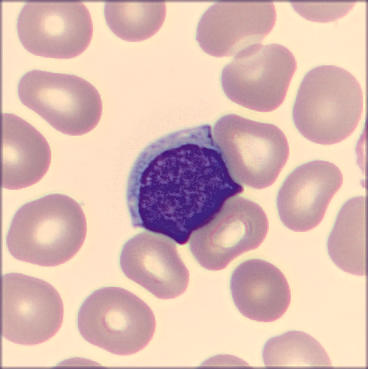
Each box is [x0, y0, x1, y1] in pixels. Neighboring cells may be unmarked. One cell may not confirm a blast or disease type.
Blood smear, cell morphology.
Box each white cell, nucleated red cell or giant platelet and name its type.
Chronic lymphocytic leukemia cell: [125, 123, 242, 245]